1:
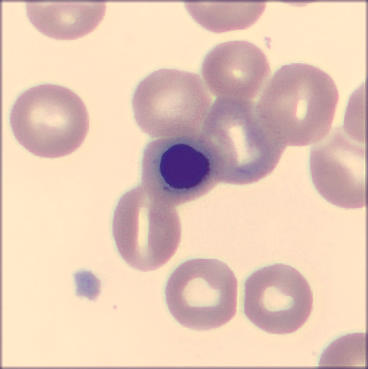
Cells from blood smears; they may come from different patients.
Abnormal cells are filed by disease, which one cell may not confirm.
Erythroblast.
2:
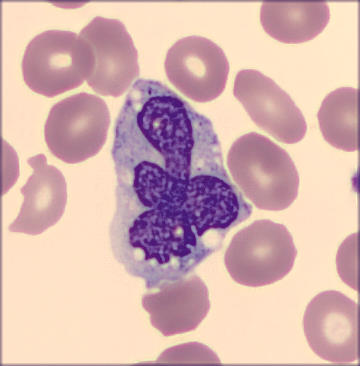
Monocyte.
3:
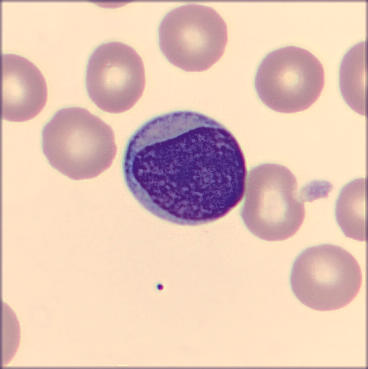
Lymphocyte.
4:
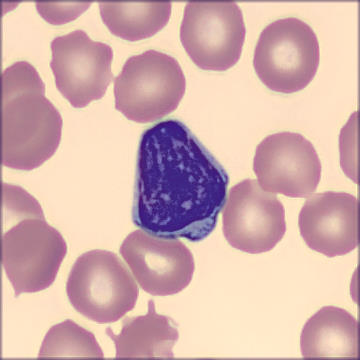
Chronic lymphocytic leukemia cell.
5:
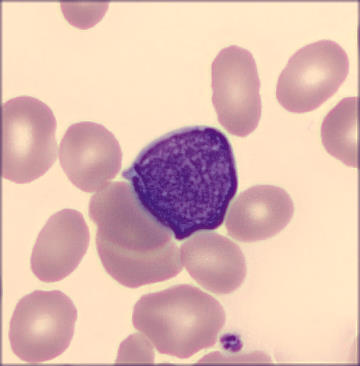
Lymphoblast.
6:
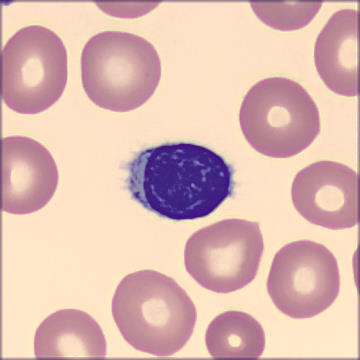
Chronic lymphocytic leukemia cell.
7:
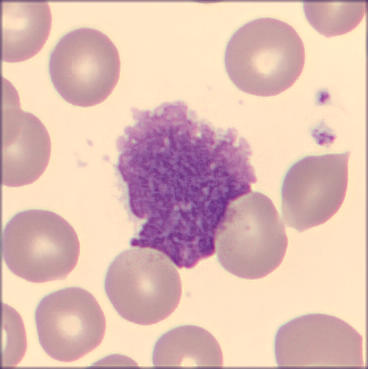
Lysed cell.
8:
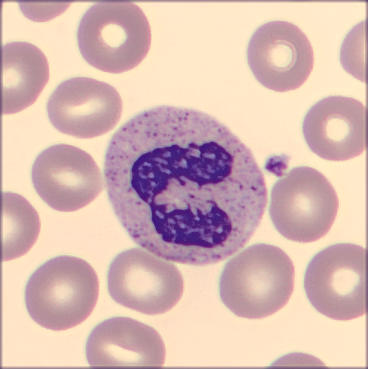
Neutrophil.